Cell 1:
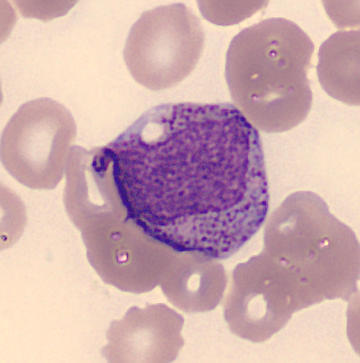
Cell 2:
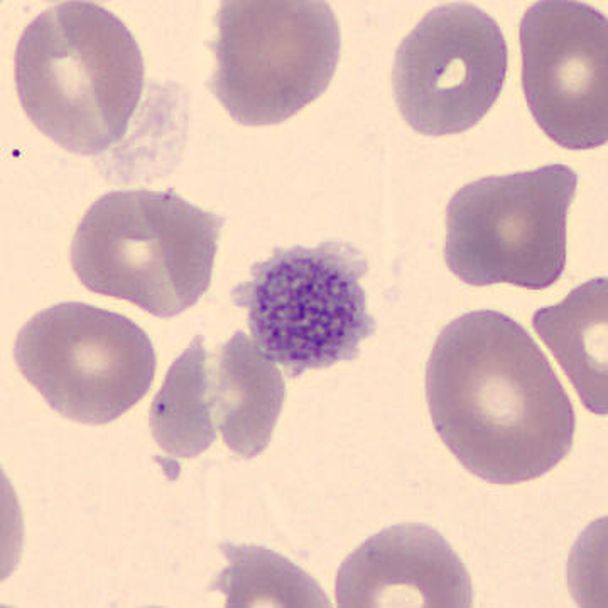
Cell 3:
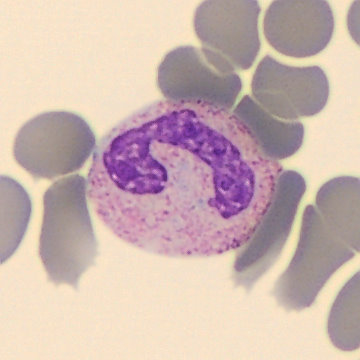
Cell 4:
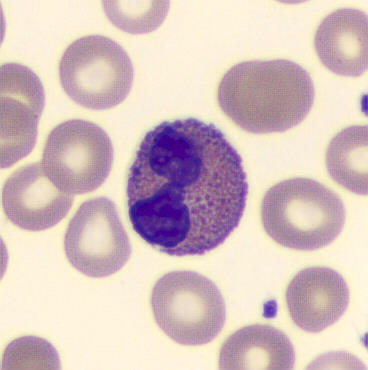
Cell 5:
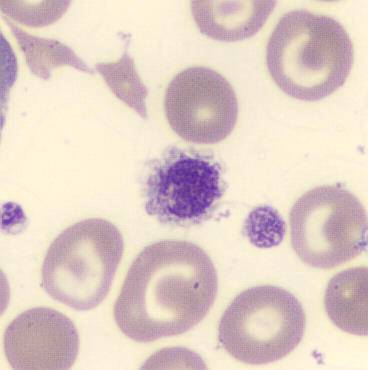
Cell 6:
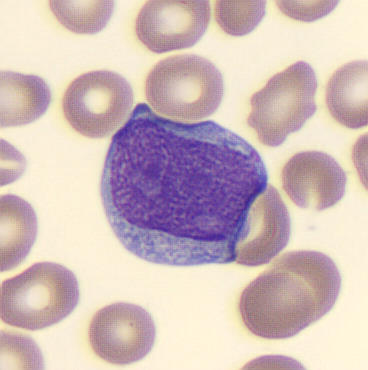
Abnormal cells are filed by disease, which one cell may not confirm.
Cells from blood smears; they may come from different patients.
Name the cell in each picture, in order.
Cell 1: promyelocyte
Cell 2: giant platelet
Cell 3: neutrophil
Cell 4: eosinophil
Cell 5: giant platelet
Cell 6: myeloblast